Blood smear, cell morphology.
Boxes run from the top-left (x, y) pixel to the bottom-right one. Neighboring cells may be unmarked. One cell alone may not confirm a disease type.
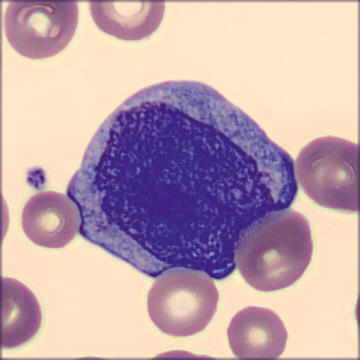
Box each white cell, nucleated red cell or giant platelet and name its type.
Acute promyelocytic leukemia (AML-M3) cell: (70, 79) to (296, 284)